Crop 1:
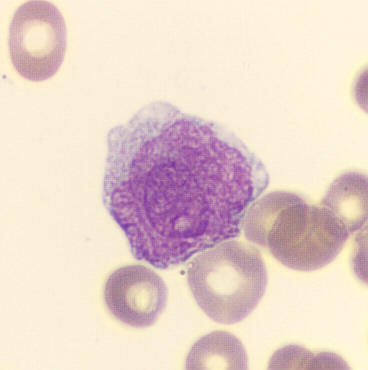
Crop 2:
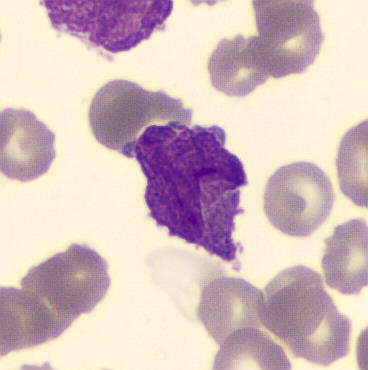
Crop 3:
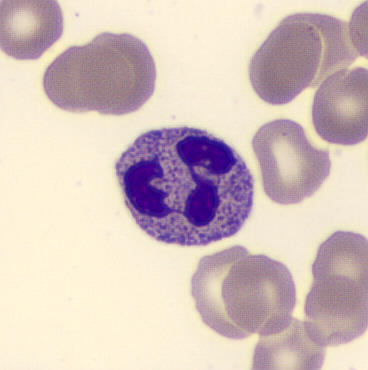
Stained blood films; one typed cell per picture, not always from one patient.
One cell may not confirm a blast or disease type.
Crop 1: acute promyelocytic leukemia (AML-M3) cell
Crop 2: acute promyelocytic leukemia (AML-M3) cell
Crop 3: neutrophil